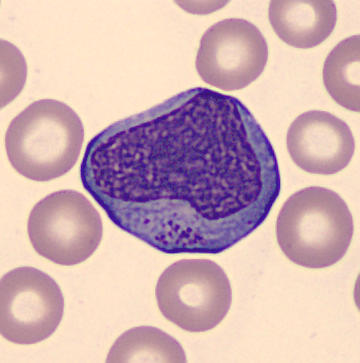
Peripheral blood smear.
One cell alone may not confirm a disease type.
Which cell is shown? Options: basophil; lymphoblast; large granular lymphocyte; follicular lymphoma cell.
The cell is a large granular lymphocyte.